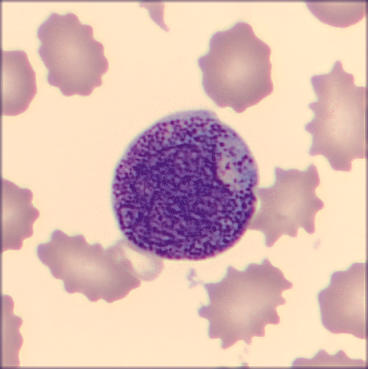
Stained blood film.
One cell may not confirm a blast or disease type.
Classified as a myelocyte.